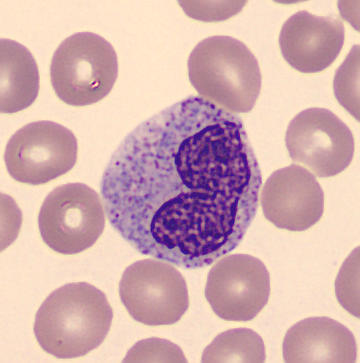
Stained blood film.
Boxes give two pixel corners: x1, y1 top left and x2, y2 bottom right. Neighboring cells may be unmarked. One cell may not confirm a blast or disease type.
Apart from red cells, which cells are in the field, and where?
Metamyelocyte: x1=98 y1=96 x2=264 y2=272